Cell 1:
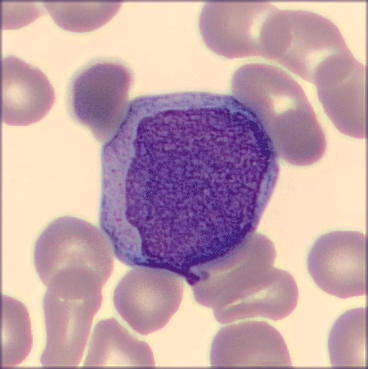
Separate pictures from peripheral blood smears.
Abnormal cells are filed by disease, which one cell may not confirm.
Myeloblast.
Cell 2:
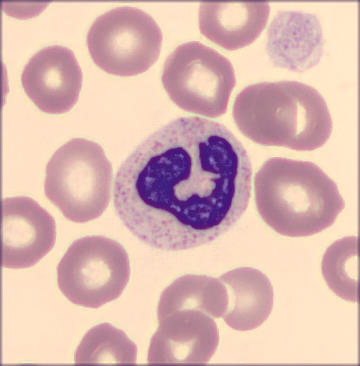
Neutrophil.
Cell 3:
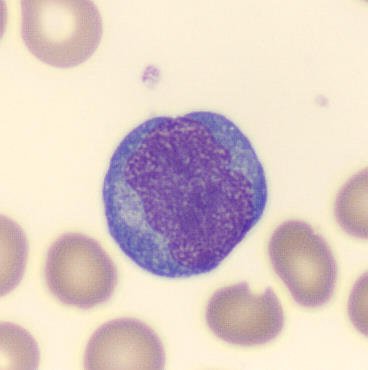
Hyperbasophilic/activated lymphocyte.